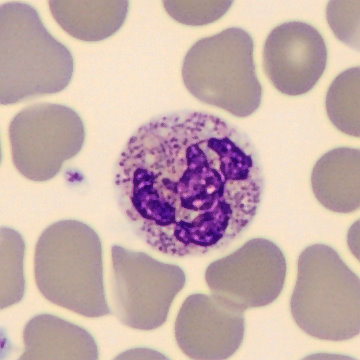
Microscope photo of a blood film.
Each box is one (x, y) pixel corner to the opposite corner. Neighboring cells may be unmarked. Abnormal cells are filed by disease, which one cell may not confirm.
Neutrophil: (111, 106) to (268, 262)